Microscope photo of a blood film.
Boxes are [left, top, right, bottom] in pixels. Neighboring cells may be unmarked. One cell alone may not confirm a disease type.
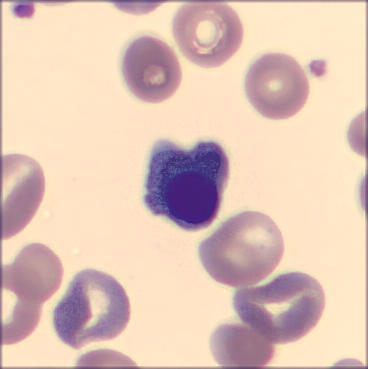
Erythroblast: [141, 135, 230, 231]